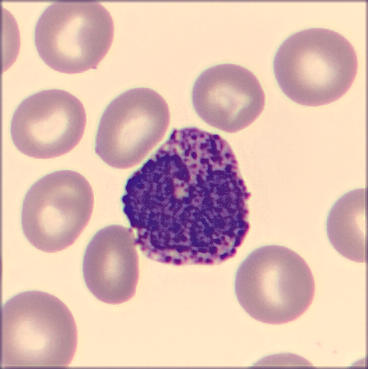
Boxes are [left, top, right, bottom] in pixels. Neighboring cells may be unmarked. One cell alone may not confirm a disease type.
Microscope photo of a blood film.
Basophil: [120, 124, 252, 268]